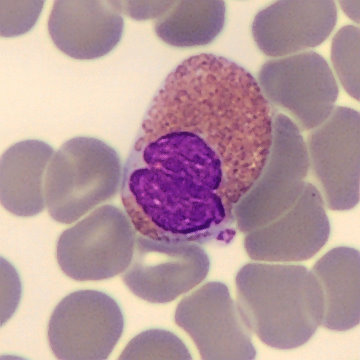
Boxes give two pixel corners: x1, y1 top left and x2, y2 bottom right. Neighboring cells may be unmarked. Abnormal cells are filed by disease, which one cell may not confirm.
Peripheral blood smear.
Eosinophil: x1=119 y1=49 x2=298 y2=248